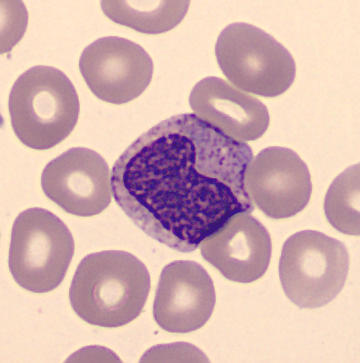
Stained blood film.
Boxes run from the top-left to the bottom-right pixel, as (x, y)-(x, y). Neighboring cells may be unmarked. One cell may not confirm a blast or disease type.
Metamyelocyte: (109, 112)-(256, 255)